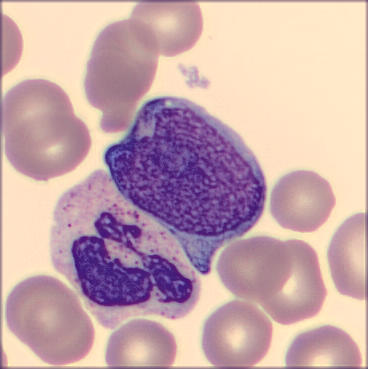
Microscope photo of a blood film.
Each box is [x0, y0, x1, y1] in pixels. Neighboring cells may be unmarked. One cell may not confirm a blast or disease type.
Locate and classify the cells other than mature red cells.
Neutrophil: [44, 164, 201, 321]
Myeloblast: [105, 101, 264, 269]